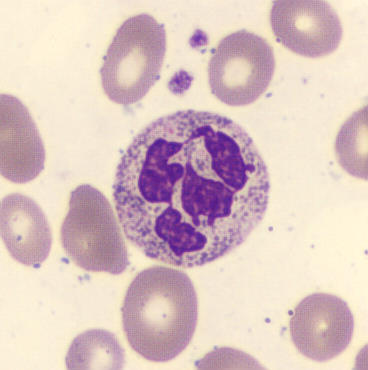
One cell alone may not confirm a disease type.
Microscope photo of a blood film.
Classified as a neutrophil.